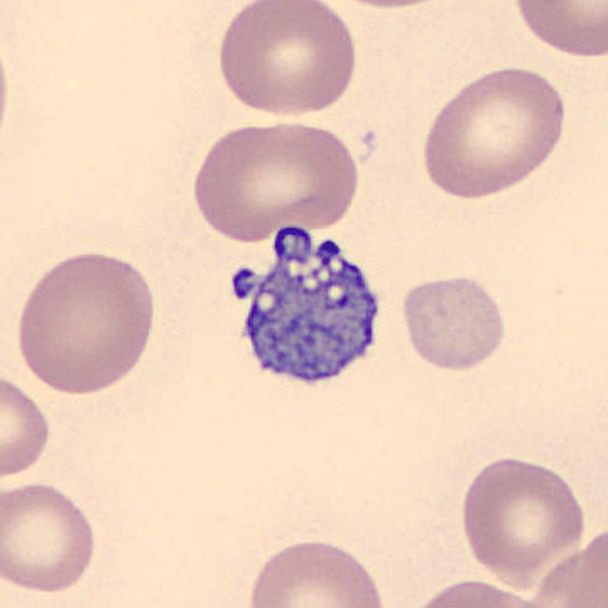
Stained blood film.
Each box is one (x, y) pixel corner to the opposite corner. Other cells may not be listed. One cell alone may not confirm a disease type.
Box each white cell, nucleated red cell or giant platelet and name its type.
Giant platelet: (238, 225) to (379, 386)